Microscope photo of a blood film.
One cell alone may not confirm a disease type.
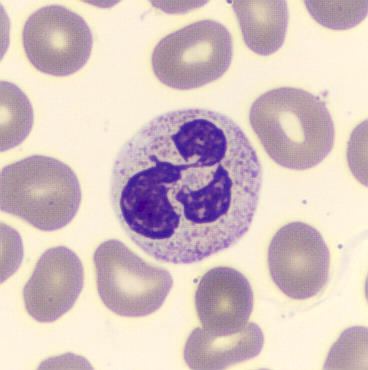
Neutrophil.